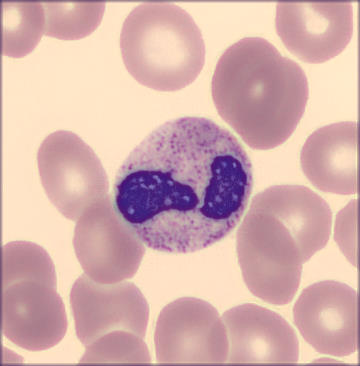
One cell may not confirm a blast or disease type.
Microscope photo of a blood film.
Neutrophil.